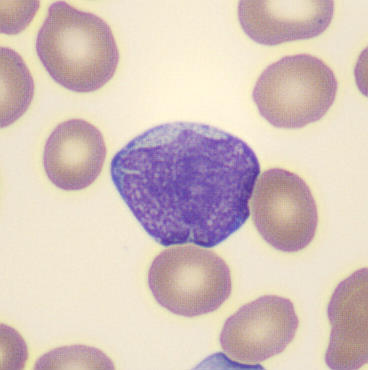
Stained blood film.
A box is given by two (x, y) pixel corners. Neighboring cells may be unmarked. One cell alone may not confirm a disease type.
Undifferentiated blast: (108, 115)-(263, 256)
Undifferentiated blast: (158, 349)-(293, 370)